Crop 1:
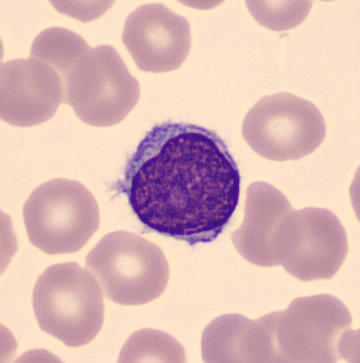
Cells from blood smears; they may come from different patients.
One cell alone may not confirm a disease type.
Marginal zone lymphoma cell.
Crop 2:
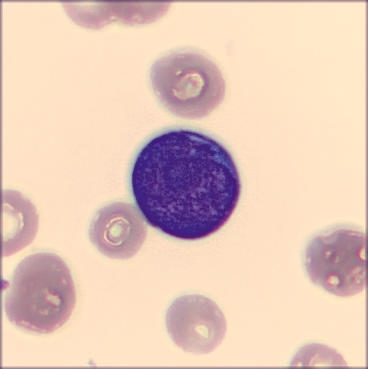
Lymphoblast.
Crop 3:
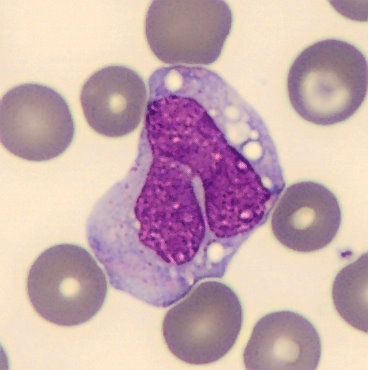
Monocyte.